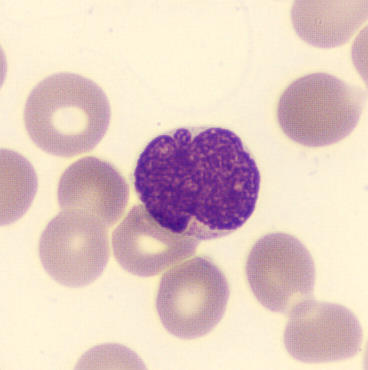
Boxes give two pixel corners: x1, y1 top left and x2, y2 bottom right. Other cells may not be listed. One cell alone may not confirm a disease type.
Stained blood film.
Myeloblast: x1=133 y1=122 x2=262 y2=241